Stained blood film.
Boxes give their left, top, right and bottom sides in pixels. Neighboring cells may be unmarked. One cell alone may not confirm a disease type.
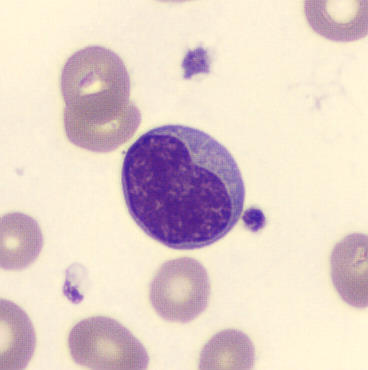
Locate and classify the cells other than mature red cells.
Lymphocyte: left=118, top=121, right=247, bottom=251